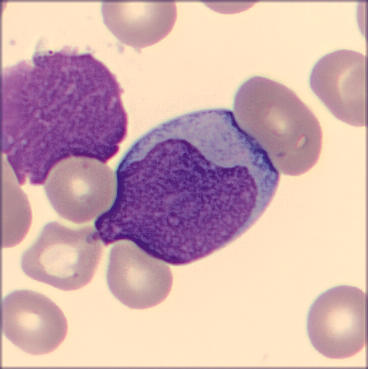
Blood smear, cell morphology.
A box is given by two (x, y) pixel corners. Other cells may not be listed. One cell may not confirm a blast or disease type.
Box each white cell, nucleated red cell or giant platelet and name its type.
Lysed cell: (0, 39)-(154, 174)
Myeloblast: (95, 107)-(279, 267)